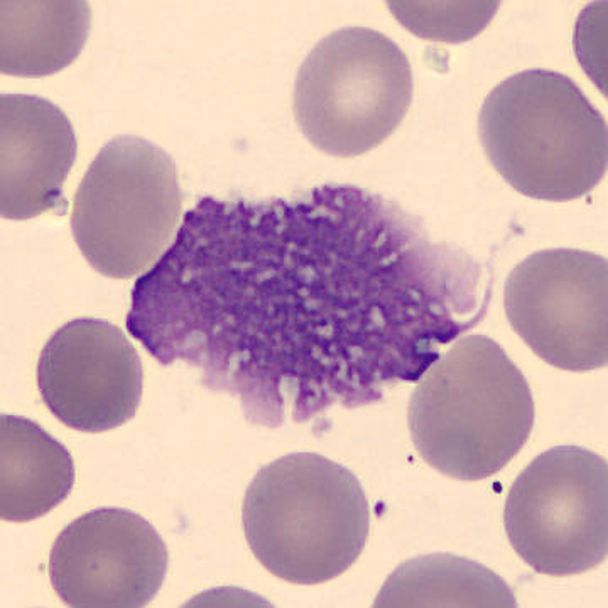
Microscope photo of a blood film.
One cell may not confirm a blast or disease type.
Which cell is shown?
This is a lysed cell.